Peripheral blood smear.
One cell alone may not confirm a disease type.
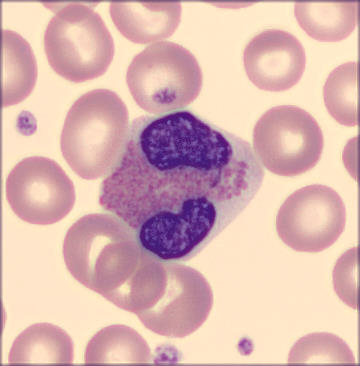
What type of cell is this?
The cell is an eosinophil.